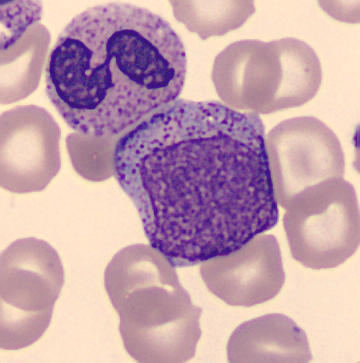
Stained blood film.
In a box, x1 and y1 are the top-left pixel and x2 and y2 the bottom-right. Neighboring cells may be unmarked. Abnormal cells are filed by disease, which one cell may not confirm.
x1=112 y1=98 x2=278 y2=267: promyelocyte